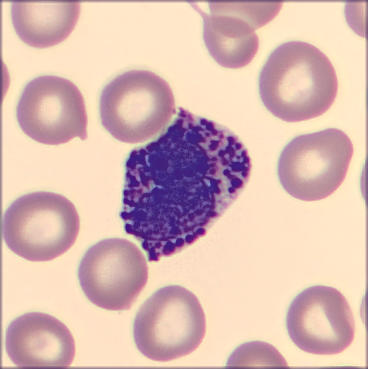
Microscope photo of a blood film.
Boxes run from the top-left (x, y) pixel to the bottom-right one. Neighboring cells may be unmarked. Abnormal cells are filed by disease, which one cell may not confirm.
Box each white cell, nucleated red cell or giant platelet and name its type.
Basophil: (117, 107) to (252, 260)